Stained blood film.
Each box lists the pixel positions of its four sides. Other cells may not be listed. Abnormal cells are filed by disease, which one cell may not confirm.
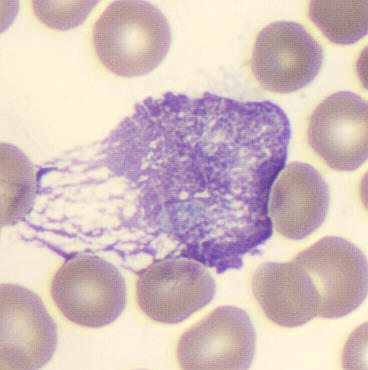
Lysed cell: left=22, top=86, right=294, bottom=279